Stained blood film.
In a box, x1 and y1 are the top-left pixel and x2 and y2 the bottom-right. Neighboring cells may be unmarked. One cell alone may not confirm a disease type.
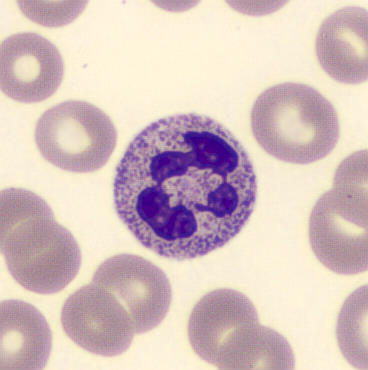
x1=111 y1=109 x2=261 y2=263: neutrophil